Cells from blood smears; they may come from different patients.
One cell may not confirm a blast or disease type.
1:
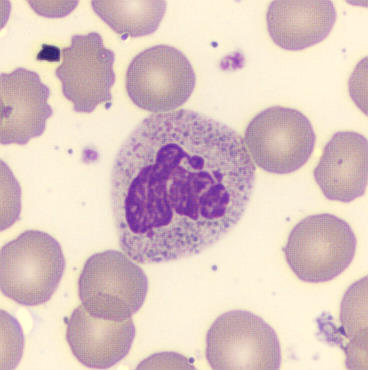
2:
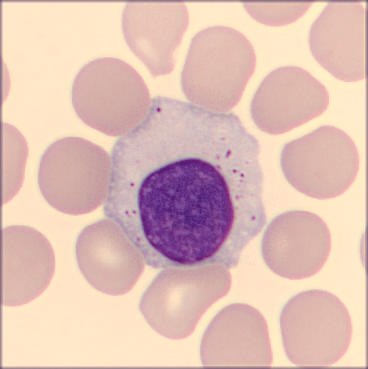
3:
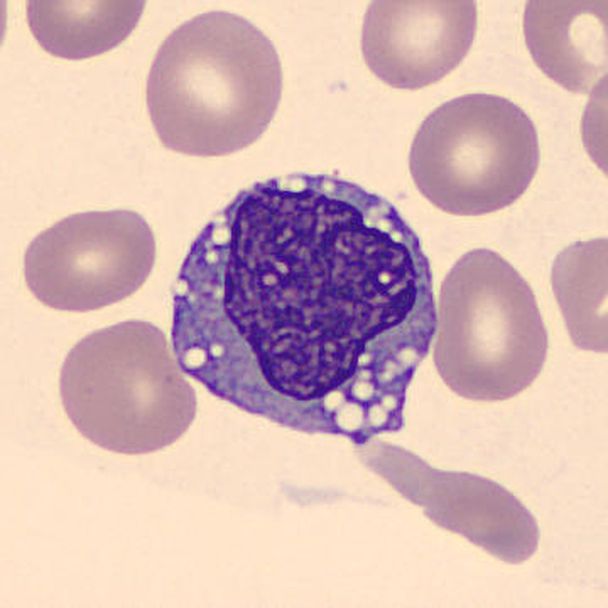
1: neutrophil
2: large granular lymphocyte
3: monocyte